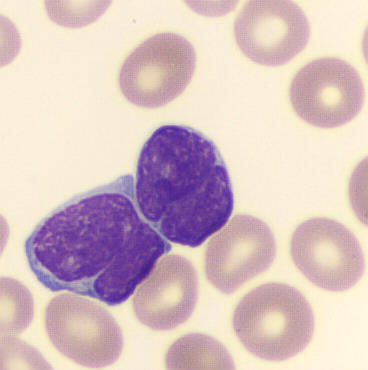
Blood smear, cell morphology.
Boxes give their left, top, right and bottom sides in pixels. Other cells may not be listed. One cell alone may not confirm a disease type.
Mantle cell lymphoma cell: left=23, top=174, right=170, bottom=306
Mantle cell lymphoma cell: left=134, top=121, right=235, bottom=248